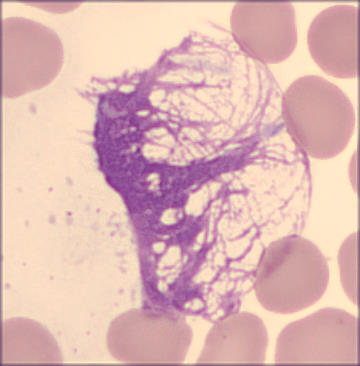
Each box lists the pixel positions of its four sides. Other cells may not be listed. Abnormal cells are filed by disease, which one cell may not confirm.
Blood smear, cell morphology.
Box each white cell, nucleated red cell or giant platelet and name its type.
Lysed cell: left=94, top=22, right=310, bottom=325